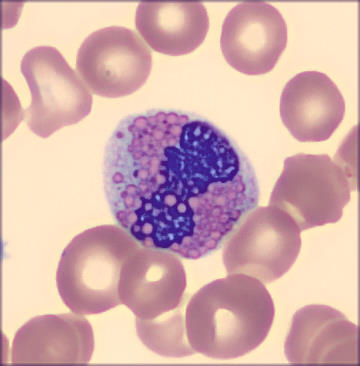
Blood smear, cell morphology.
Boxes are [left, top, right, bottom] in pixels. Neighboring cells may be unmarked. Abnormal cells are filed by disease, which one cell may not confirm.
Eosinophil: [100, 104, 257, 259]